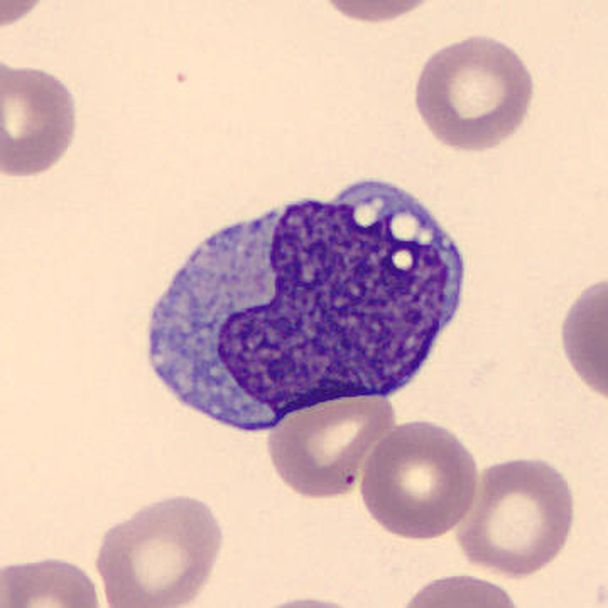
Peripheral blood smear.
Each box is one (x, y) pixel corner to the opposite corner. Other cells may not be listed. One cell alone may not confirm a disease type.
Monoblast: (145, 177) to (470, 435)